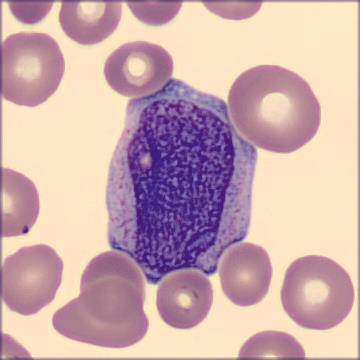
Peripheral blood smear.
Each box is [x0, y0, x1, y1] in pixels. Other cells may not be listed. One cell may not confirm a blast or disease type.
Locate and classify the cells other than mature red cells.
Acute promyelocytic leukemia (AML-M3) cell: [104, 78, 257, 285]